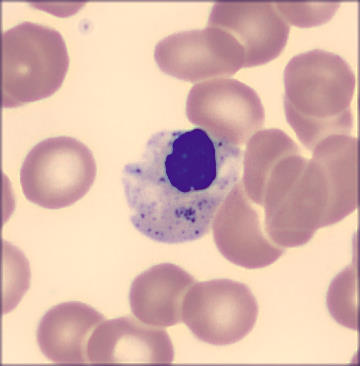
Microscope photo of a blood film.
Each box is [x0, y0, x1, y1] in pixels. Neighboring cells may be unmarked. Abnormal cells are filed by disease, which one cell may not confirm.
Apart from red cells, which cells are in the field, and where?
Erythroblast: [119, 125, 238, 245]